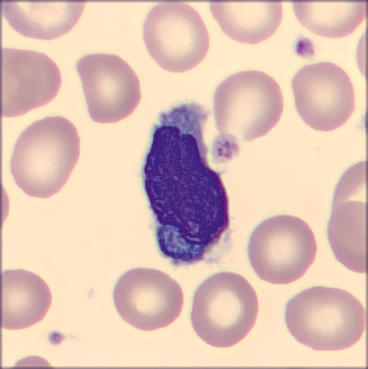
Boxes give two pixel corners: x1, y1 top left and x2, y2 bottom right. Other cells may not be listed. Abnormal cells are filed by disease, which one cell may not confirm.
Stained blood film.
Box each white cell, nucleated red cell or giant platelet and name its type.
Sézary cell: x1=137 y1=100 x2=229 y2=266